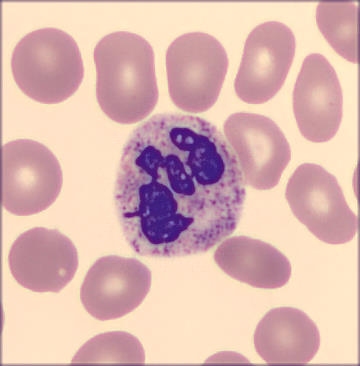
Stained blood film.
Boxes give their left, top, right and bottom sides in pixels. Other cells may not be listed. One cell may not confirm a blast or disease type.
Neutrophil: left=110, top=112, right=245, bottom=259